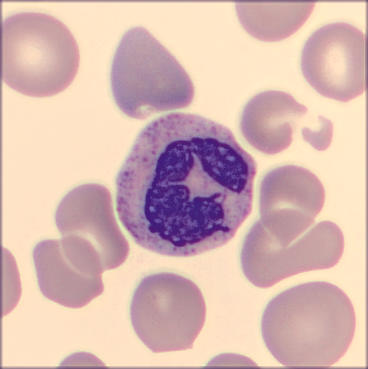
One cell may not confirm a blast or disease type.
Stained blood film.
Neutrophil.